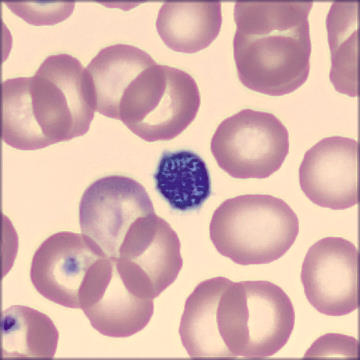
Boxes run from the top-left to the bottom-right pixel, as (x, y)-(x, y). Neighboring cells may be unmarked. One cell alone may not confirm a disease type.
Peripheral blood smear.
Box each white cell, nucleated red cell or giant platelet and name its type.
Giant platelet: (153, 150)-(213, 212)